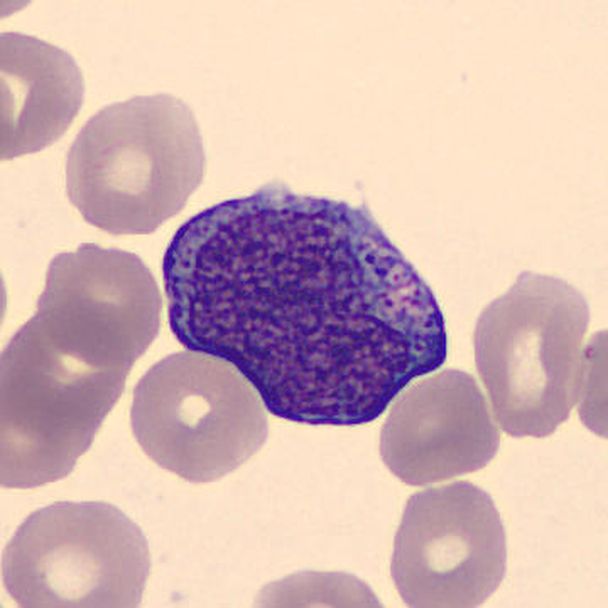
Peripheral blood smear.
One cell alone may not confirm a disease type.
Cell type: myeloblast.